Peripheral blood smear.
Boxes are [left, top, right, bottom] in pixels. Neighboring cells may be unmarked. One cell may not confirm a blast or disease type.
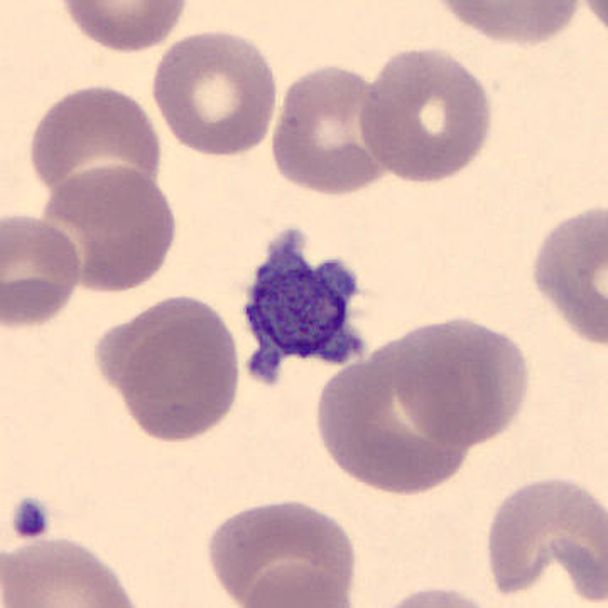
Giant platelet: [240, 226, 365, 372]